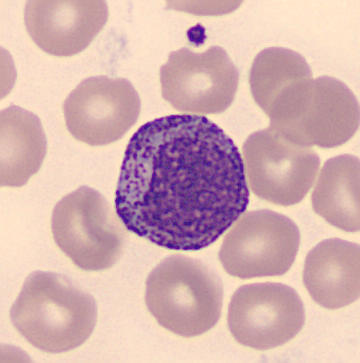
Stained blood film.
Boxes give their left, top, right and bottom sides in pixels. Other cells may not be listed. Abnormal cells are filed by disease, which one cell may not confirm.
Myelocyte: left=112, top=113, right=250, bottom=253